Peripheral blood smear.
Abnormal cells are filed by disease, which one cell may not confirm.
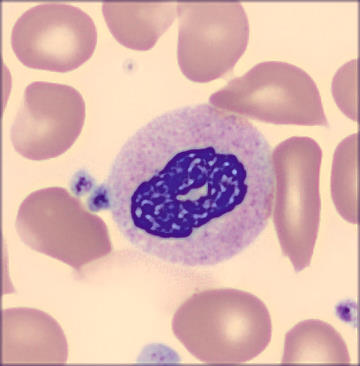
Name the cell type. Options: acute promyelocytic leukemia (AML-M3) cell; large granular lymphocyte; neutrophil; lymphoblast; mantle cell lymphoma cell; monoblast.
Neutrophil.